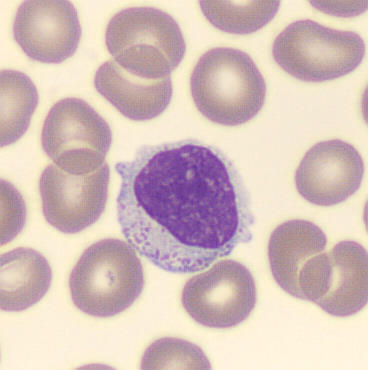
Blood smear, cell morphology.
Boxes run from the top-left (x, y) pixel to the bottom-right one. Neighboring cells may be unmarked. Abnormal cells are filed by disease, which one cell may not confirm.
Large granular lymphocyte: (113, 138) to (253, 276)